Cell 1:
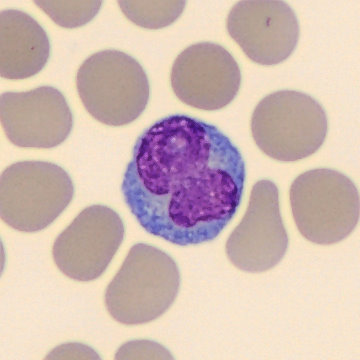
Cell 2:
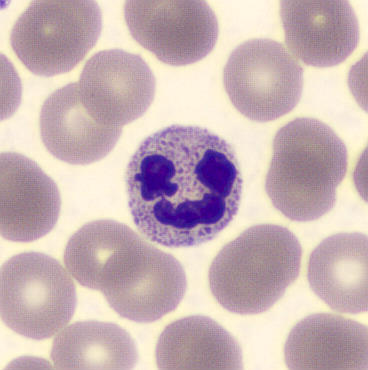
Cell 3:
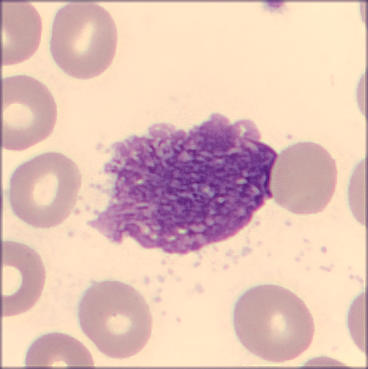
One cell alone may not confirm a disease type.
Stained blood films; one typed cell per picture, not always from one patient.
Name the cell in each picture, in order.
Cell 1: hyperbasophilic/activated lymphocyte
Cell 2: neutrophil
Cell 3: lysed cell